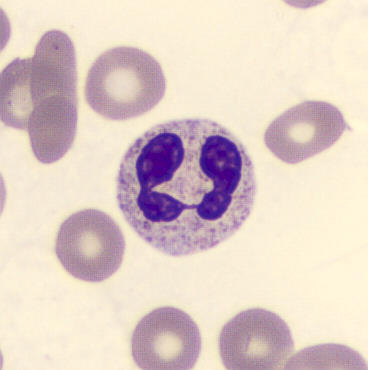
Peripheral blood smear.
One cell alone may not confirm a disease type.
Classified as a neutrophil.